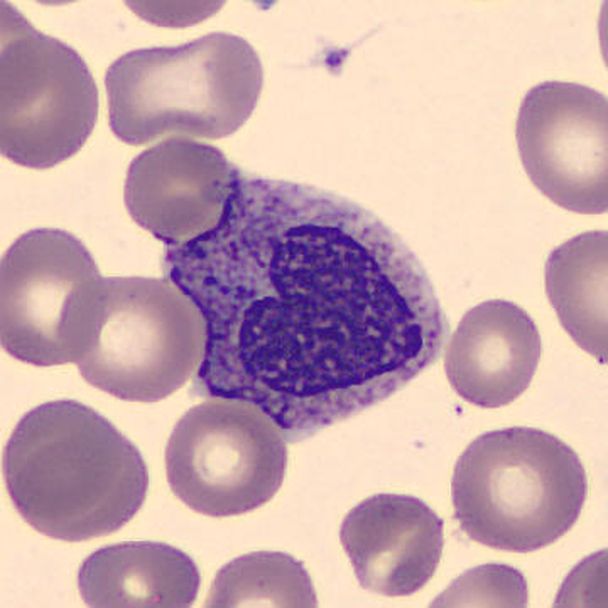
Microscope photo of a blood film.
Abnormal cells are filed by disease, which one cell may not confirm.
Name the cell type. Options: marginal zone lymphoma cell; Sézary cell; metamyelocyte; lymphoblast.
This is a metamyelocyte.